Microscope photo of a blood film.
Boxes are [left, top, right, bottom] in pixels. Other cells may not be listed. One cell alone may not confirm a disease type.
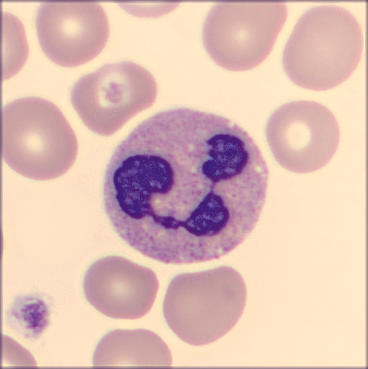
Neutrophil: [101, 106, 269, 266]